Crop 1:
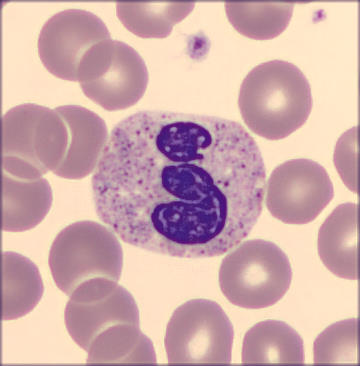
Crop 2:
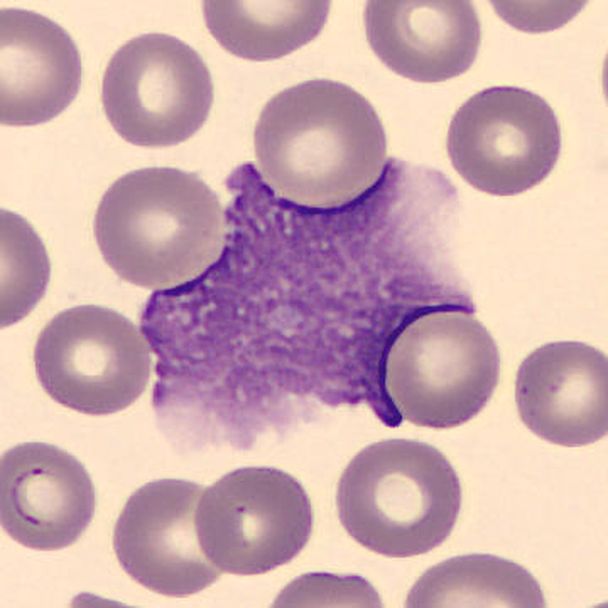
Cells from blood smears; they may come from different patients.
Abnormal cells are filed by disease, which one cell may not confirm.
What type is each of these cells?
Crop 1: neutrophil
Crop 2: lysed cell